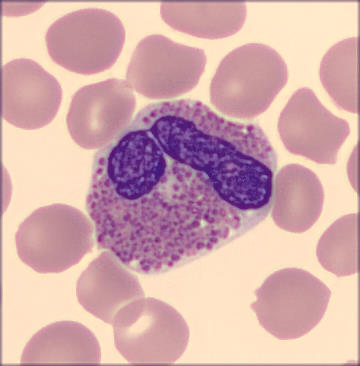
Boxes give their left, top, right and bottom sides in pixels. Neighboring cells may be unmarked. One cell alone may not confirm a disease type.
Stained blood film.
Eosinophil: left=83, top=95, right=278, bottom=275